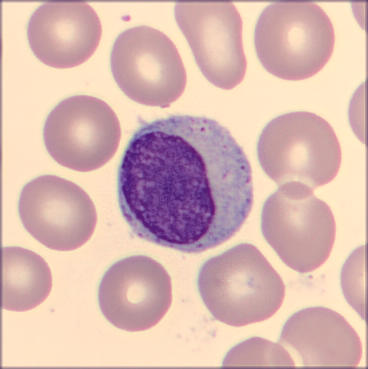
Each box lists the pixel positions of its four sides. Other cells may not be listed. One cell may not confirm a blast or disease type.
Peripheral blood smear.
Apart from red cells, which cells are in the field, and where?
Large granular lymphocyte: left=115, top=114, right=255, bottom=255